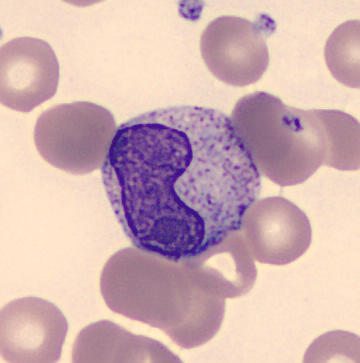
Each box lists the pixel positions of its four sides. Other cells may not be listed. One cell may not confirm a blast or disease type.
Microscope photo of a blood film.
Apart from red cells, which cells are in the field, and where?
Metamyelocyte: left=99, top=104, right=259, bottom=263